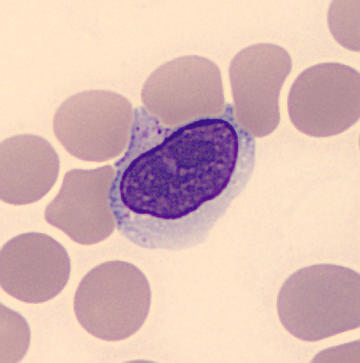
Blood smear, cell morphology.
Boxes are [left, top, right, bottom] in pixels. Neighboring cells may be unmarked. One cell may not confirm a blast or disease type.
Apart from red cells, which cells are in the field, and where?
Large granular lymphocyte: [109, 109, 255, 252]